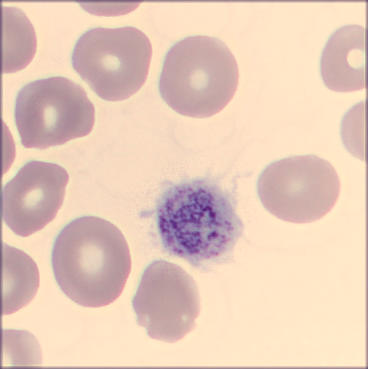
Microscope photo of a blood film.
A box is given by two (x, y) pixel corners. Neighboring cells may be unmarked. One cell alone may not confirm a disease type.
Giant platelet: (154, 179)-(242, 266)